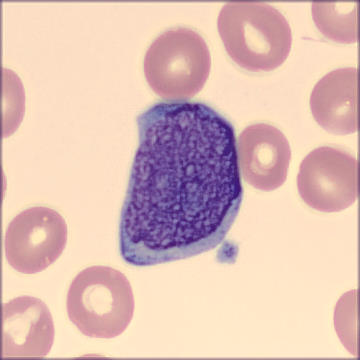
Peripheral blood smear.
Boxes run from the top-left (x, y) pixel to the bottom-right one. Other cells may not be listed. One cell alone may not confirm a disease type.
Undifferentiated blast: (115, 99) to (246, 265)